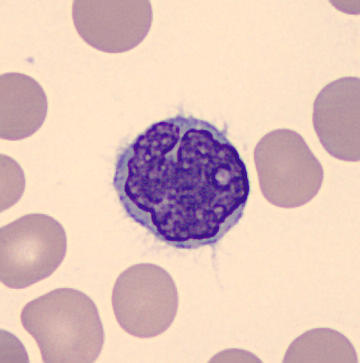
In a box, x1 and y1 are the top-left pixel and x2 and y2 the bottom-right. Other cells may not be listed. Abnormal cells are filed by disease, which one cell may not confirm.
Microscope photo of a blood film.
x1=111 y1=112 x2=252 y2=253: mantle cell lymphoma cell